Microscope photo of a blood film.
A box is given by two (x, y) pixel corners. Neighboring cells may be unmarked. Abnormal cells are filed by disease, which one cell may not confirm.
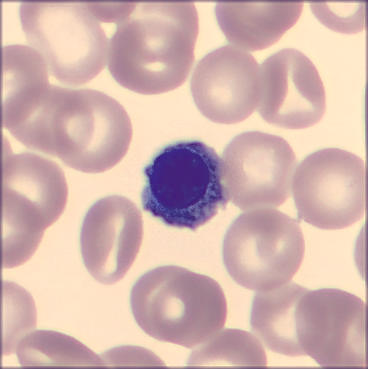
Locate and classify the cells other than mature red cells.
Erythroblast: (138, 137)-(226, 229)